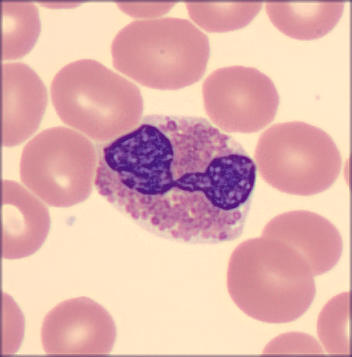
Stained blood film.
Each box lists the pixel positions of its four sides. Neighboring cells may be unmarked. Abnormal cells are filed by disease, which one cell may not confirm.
left=93, top=111, right=258, bottom=248: eosinophil